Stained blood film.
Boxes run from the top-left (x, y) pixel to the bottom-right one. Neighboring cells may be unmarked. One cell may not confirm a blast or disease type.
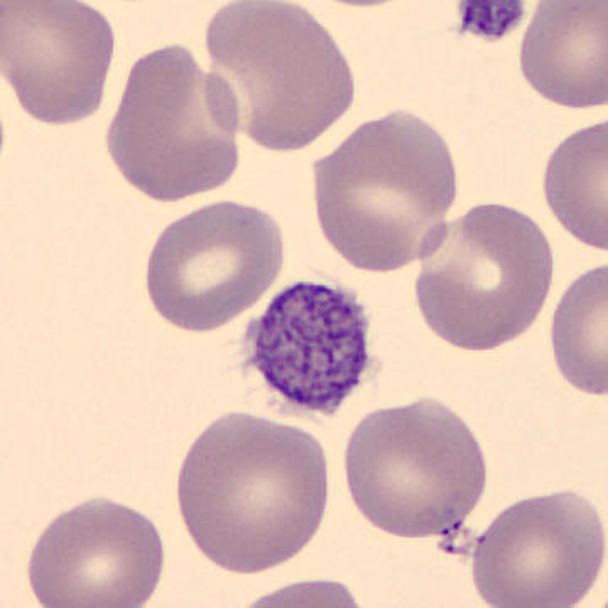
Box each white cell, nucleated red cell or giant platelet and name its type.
Giant platelet: (242, 284) to (375, 412)